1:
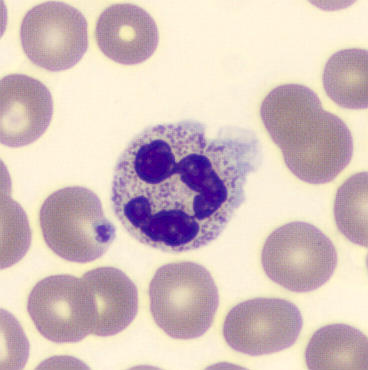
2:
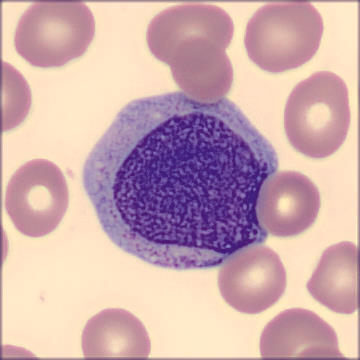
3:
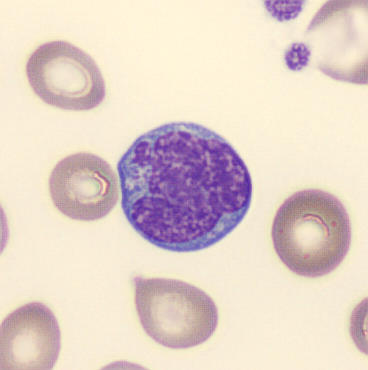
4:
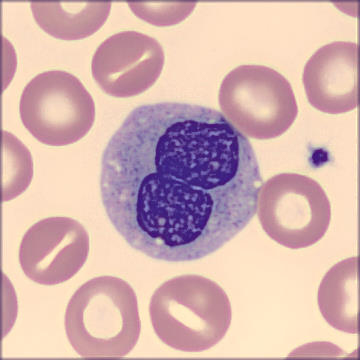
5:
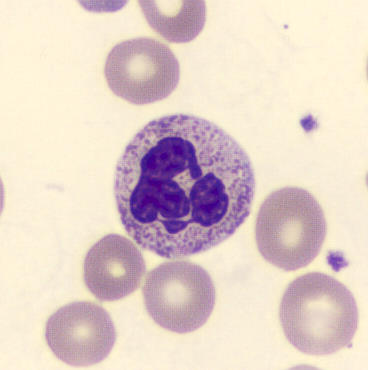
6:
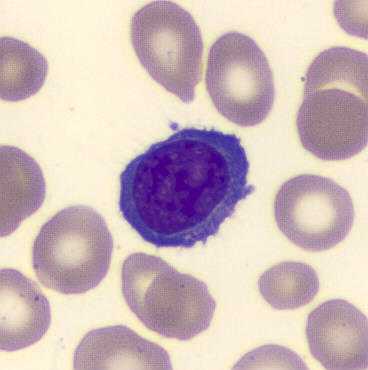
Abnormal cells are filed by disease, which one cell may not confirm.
Cells from blood smears; they may come from different patients.
1: neutrophil
2: acute promyelocytic leukemia (AML-M3) cell
3: hyperbasophilic/activated lymphocyte
4: monocyte
5: neutrophil
6: hyperbasophilic/activated lymphocyte